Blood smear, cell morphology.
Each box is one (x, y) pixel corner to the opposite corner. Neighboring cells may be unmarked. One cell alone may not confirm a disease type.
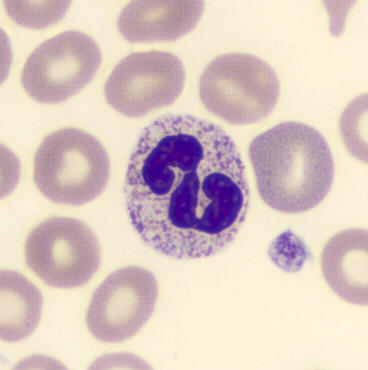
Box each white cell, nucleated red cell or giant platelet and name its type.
Neutrophil: (121, 111) to (252, 263)